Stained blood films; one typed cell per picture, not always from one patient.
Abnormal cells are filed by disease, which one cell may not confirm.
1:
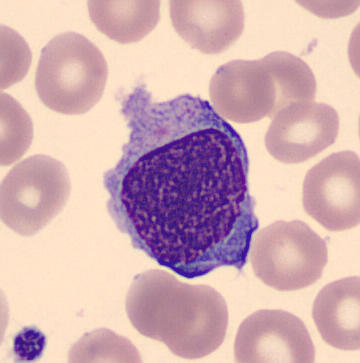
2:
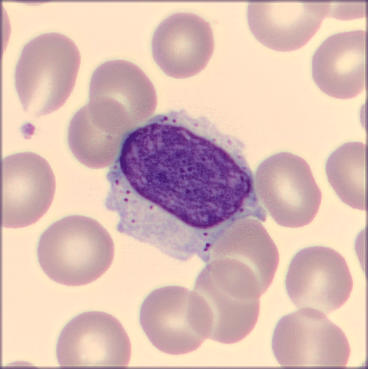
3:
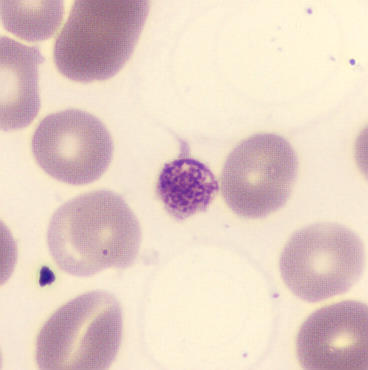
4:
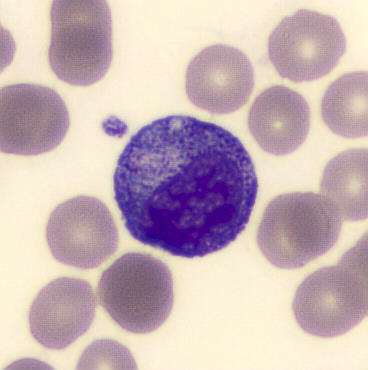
1: hyperbasophilic/activated lymphocyte
2: large granular lymphocyte
3: giant platelet
4: promyelocyte